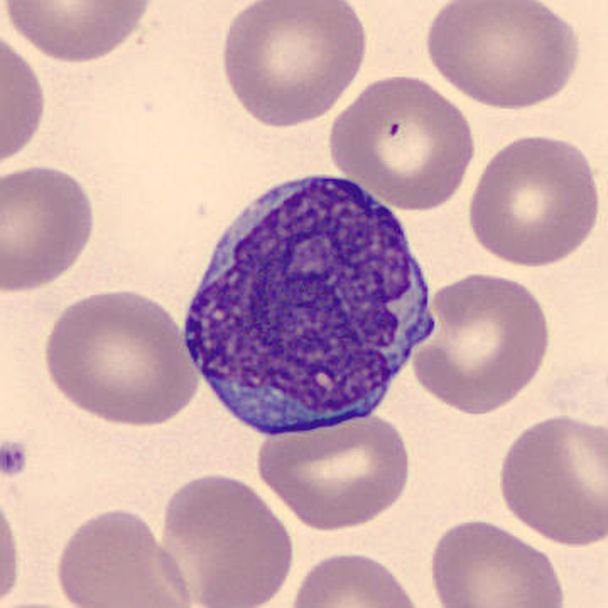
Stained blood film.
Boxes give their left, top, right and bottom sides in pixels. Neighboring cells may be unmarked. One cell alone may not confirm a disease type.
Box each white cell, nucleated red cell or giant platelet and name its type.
Marginal zone lymphoma cell: left=181, top=176, right=433, bottom=437